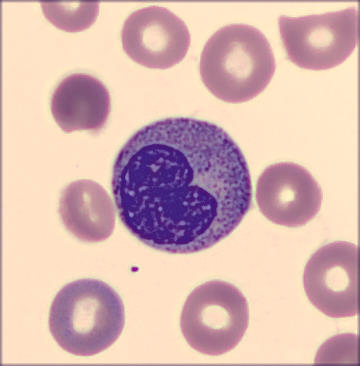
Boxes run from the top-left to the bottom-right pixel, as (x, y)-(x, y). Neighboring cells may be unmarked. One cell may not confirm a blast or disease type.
Stained blood film.
Metamyelocyte: (108, 115)-(254, 258)